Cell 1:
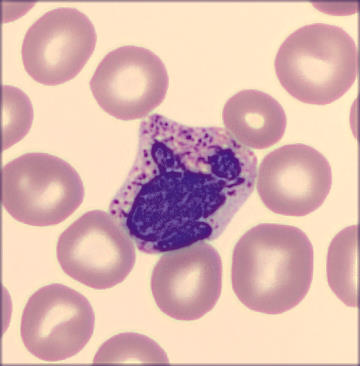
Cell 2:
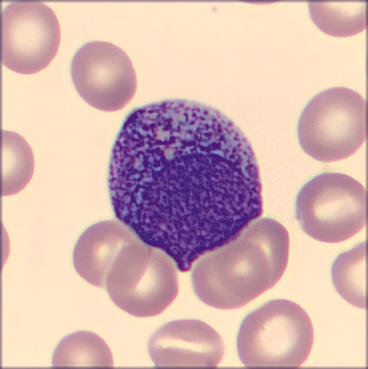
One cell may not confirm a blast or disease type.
Stained blood films; one typed cell per picture, not always from one patient.
Cell 1: basophil
Cell 2: promyelocyte